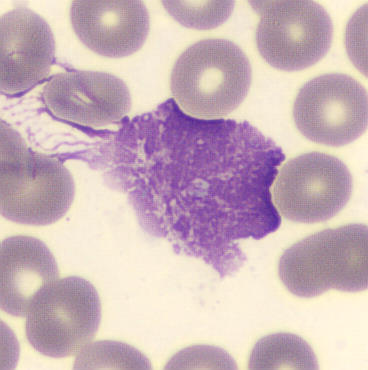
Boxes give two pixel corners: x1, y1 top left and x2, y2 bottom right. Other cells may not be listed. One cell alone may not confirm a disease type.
Peripheral blood smear.
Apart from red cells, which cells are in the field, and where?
Lysed cell: x1=103 y1=97 x2=287 y2=280